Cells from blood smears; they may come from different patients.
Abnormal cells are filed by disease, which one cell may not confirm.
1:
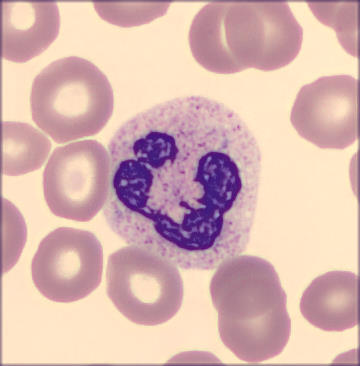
Neutrophil.
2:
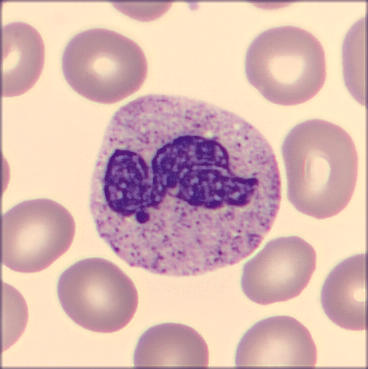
Neutrophil.
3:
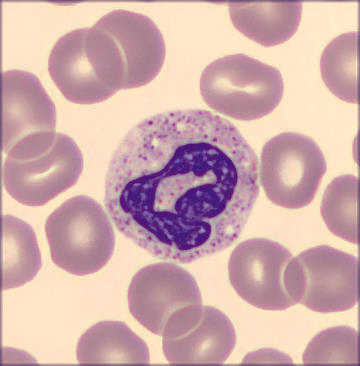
Neutrophil.
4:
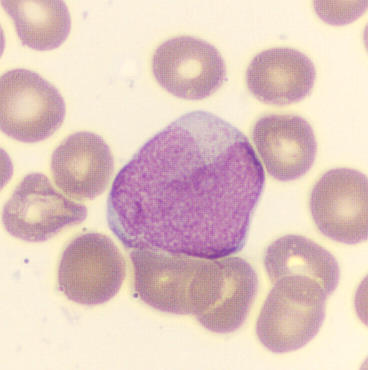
Acute promyelocytic leukemia (AML-M3) cell.
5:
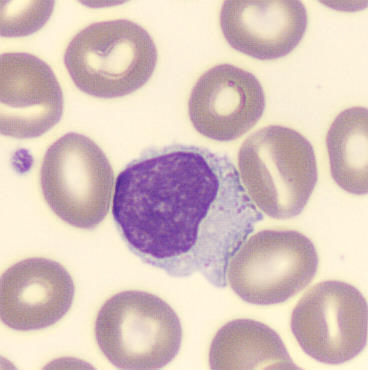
Large granular lymphocyte.
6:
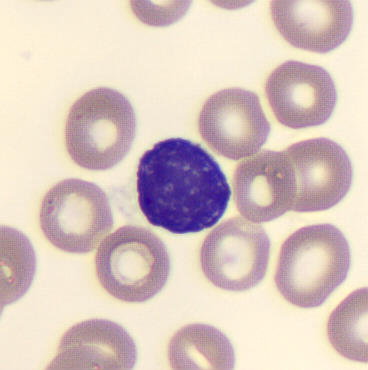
Lymphoblast.
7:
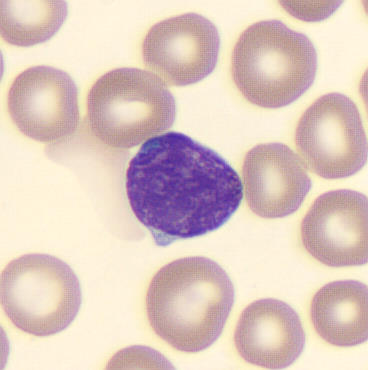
Lymphoblast.
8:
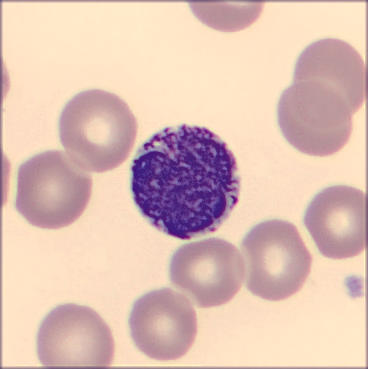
Basophil.